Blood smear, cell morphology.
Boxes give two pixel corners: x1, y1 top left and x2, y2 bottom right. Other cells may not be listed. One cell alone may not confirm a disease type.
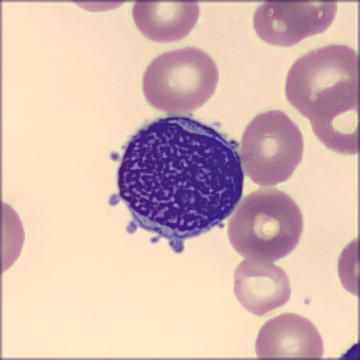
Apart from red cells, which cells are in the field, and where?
Undifferentiated blast: x1=113 y1=113 x2=245 y2=250
Undifferentiated blast: x1=328 y1=335 x2=360 y2=360